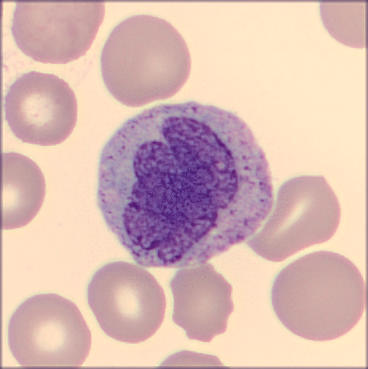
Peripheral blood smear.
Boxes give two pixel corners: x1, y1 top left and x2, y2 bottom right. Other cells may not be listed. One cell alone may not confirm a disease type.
x1=95 y1=100 x2=271 y2=270: monocyte